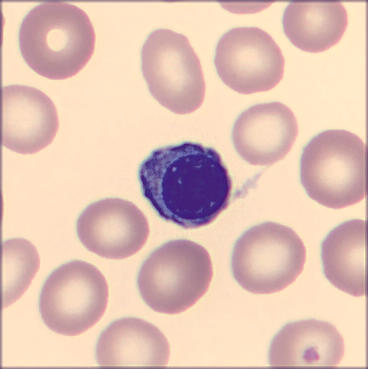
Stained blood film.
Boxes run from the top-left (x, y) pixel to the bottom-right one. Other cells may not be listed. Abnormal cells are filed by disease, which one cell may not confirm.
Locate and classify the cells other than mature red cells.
Erythroblast: (137, 138) to (231, 228)